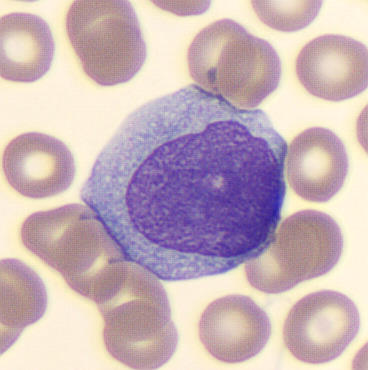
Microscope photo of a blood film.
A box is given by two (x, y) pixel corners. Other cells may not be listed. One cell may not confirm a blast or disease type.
Monoblast: (82, 80)-(294, 283)